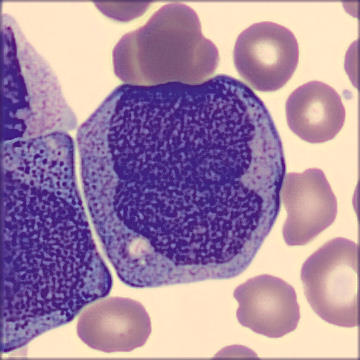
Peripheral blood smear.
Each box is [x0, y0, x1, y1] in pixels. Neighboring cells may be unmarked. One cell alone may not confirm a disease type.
[0, 130, 86, 334]: acute promyelocytic leukemia (AML-M3) cell
[79, 74, 284, 287]: acute promyelocytic leukemia (AML-M3) cell